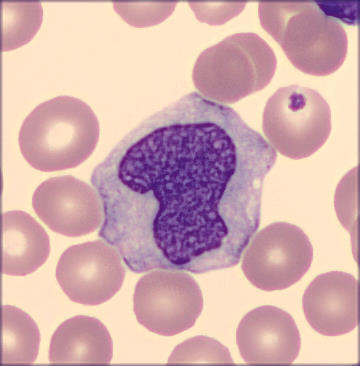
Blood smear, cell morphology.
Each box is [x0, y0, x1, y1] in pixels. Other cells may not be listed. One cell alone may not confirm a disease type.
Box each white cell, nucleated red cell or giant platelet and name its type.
Monocyte: [90, 91, 275, 276]